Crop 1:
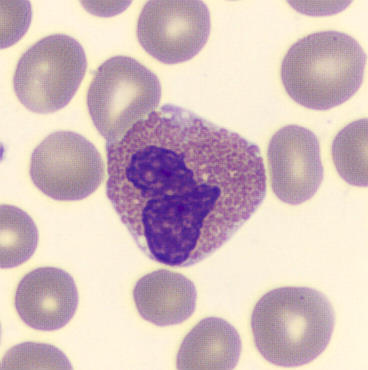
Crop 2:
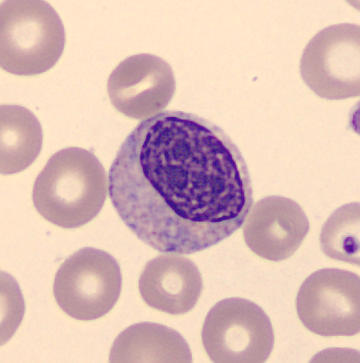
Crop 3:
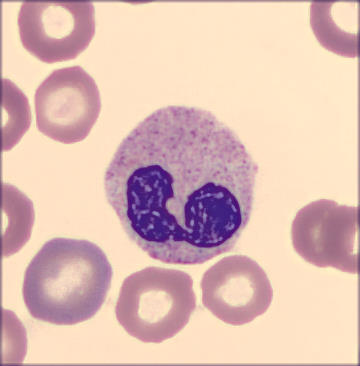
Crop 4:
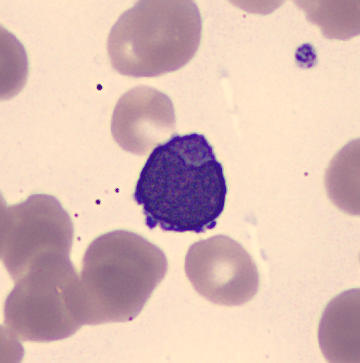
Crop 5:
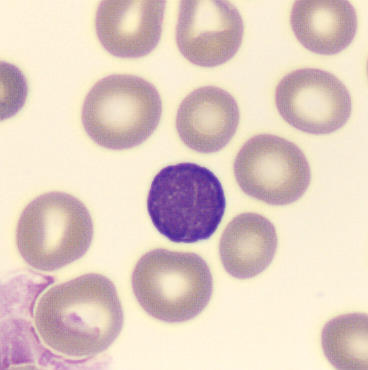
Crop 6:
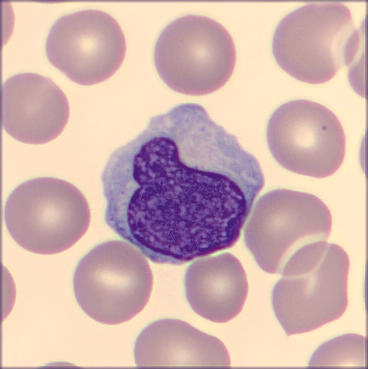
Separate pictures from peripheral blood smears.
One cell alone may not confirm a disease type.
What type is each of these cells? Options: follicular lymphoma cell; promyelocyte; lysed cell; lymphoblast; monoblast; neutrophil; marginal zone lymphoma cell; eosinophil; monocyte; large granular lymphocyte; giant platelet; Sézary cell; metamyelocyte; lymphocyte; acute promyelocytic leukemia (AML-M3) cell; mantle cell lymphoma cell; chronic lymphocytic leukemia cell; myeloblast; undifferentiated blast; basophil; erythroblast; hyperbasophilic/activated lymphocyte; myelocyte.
Crop 1: eosinophil
Crop 2: myelocyte
Crop 3: neutrophil
Crop 4: acute promyelocytic leukemia (AML-M3) cell
Crop 5: follicular lymphoma cell
Crop 6: hyperbasophilic/activated lymphocyte